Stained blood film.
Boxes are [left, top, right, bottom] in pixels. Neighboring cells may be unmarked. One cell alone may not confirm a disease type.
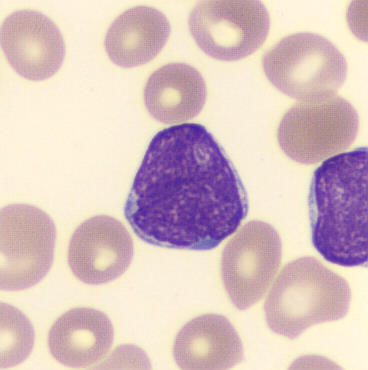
Mantle cell lymphoma cell: [123, 121, 250, 254]
Mantle cell lymphoma cell: [306, 143, 367, 267]